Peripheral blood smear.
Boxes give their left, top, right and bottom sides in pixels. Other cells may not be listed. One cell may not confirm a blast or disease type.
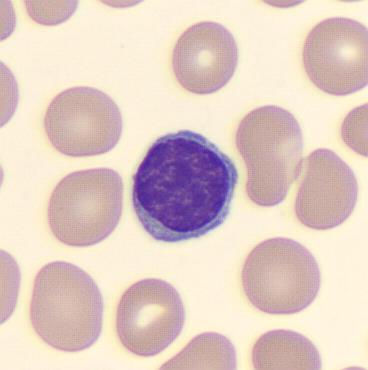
Chronic lymphocytic leukemia cell: left=129, top=126, right=240, bottom=245